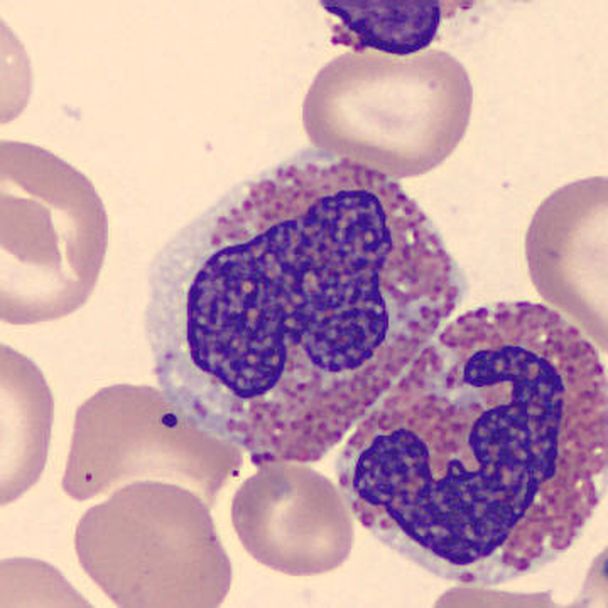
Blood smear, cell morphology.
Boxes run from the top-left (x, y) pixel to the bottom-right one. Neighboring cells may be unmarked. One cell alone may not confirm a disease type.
(146, 146) to (455, 465): eosinophil
(339, 293) to (608, 591): eosinophil